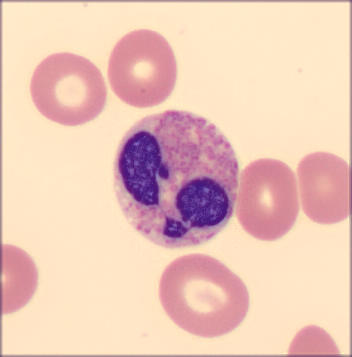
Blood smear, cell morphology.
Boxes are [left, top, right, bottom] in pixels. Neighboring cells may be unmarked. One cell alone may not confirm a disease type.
[111, 109, 241, 251]: eosinophil